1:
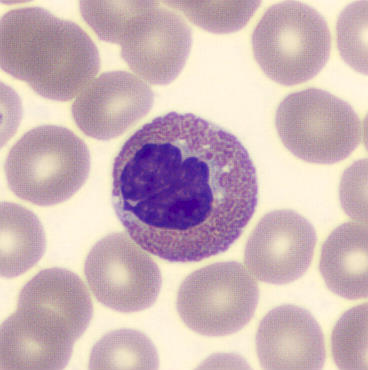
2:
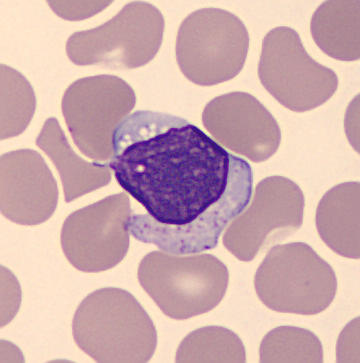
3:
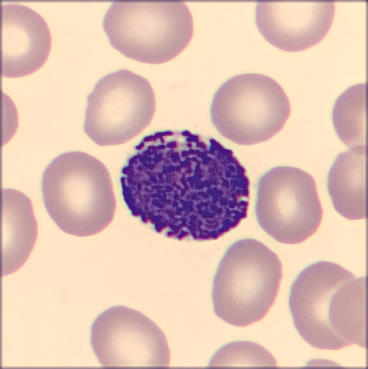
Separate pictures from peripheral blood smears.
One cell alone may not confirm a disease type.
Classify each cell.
1: eosinophil
2: large granular lymphocyte
3: basophil